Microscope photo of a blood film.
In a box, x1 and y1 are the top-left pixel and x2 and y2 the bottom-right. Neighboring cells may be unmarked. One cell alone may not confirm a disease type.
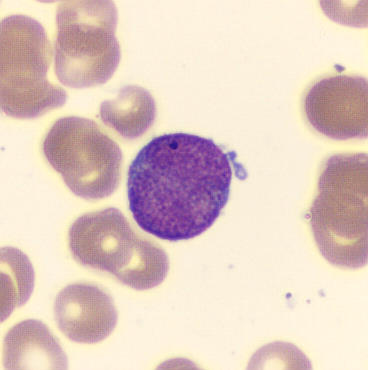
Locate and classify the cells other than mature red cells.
Acute promyelocytic leukemia (AML-M3) cell: x1=125 y1=128 x2=234 y2=242